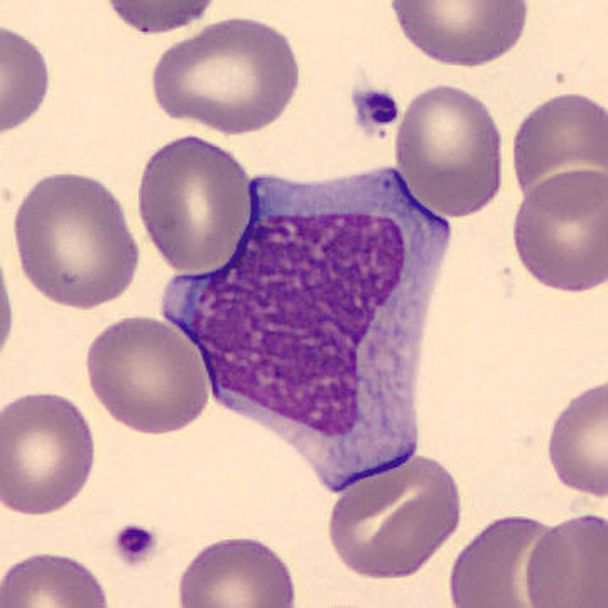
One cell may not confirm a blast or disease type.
Peripheral blood smear.
Cell type: hyperbasophilic/activated lymphocyte.